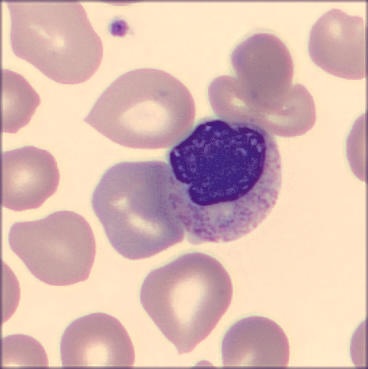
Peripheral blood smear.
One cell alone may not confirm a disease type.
Cell type: neutrophil.